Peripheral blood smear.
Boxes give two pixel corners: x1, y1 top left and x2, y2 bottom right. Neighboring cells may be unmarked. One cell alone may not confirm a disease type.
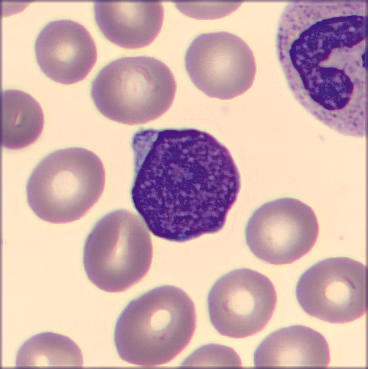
Lymphoblast: x1=128 y1=125 x2=241 y2=242
Neutrophil: x1=274 y1=2 x2=367 y2=138